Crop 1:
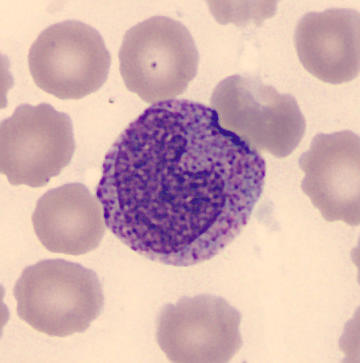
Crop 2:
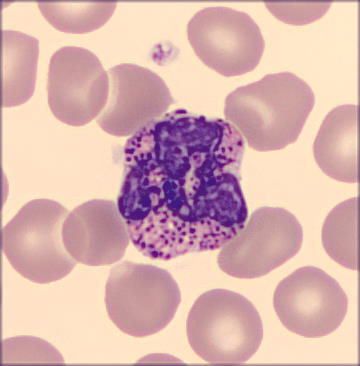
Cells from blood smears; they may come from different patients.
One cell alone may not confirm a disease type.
Crop 1: metamyelocyte
Crop 2: basophil